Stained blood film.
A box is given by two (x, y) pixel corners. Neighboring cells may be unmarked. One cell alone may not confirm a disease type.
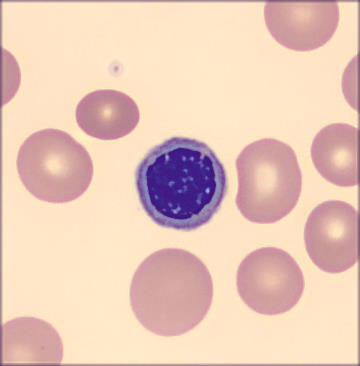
Erythroblast: (134, 134)-(227, 232)